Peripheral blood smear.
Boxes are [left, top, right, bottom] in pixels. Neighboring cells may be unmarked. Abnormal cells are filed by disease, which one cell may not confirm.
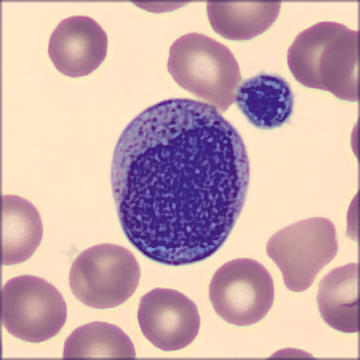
Acute promyelocytic leukemia (AML-M3) cell: [108, 98, 252, 266]